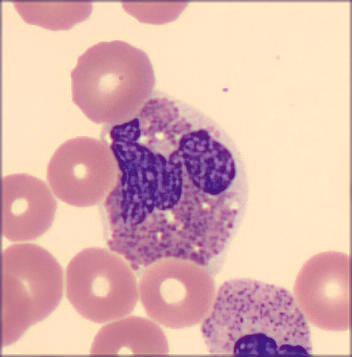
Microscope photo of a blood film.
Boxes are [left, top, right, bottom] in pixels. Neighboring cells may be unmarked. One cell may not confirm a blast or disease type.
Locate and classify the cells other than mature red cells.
Eosinophil: [96, 95, 249, 273]
Eosinophil: [200, 277, 317, 355]